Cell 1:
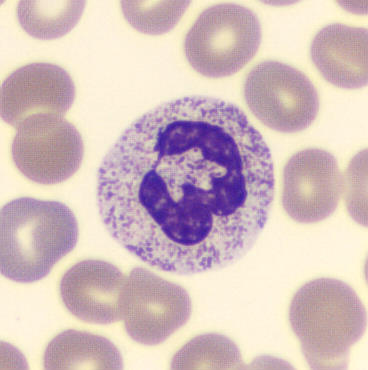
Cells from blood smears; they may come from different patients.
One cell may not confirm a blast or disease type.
Neutrophil.
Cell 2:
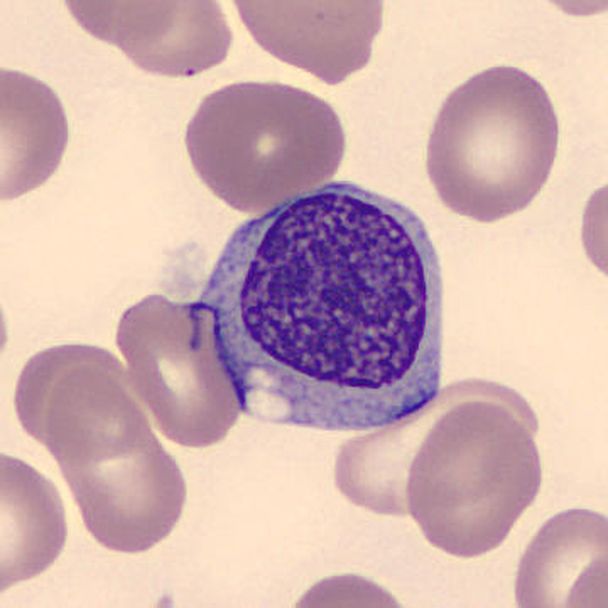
Myeloblast.
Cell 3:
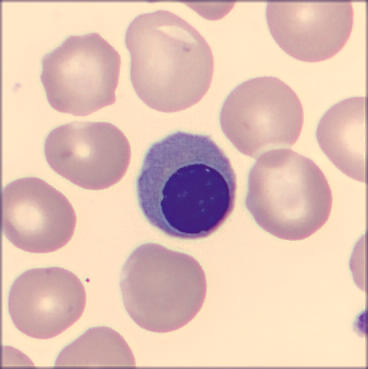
Erythroblast.
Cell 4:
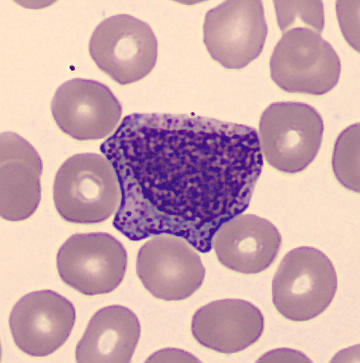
Myelocyte.
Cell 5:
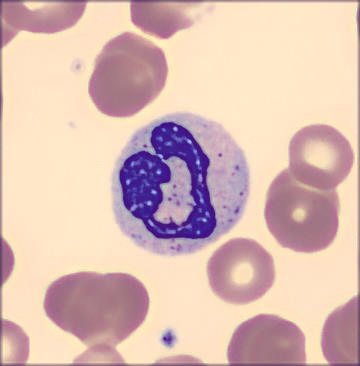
Neutrophil.
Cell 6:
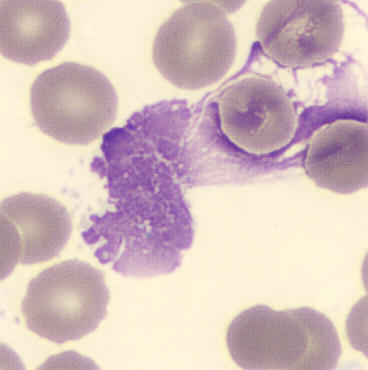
Lysed cell.